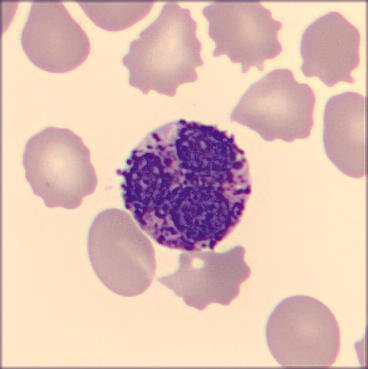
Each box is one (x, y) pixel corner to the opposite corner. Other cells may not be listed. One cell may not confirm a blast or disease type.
Microscope photo of a blood film.
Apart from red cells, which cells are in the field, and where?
Basophil: (117, 117) to (254, 252)